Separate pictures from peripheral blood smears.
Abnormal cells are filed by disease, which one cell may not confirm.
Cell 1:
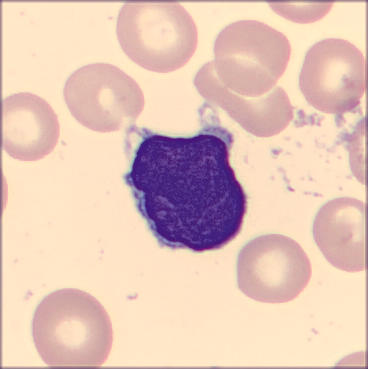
Sézary cell.
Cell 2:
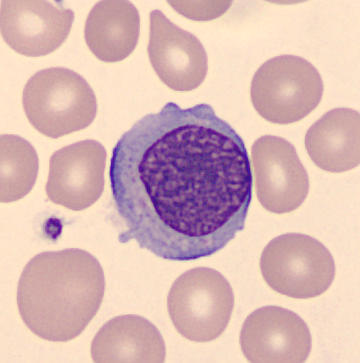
Hyperbasophilic/activated lymphocyte.